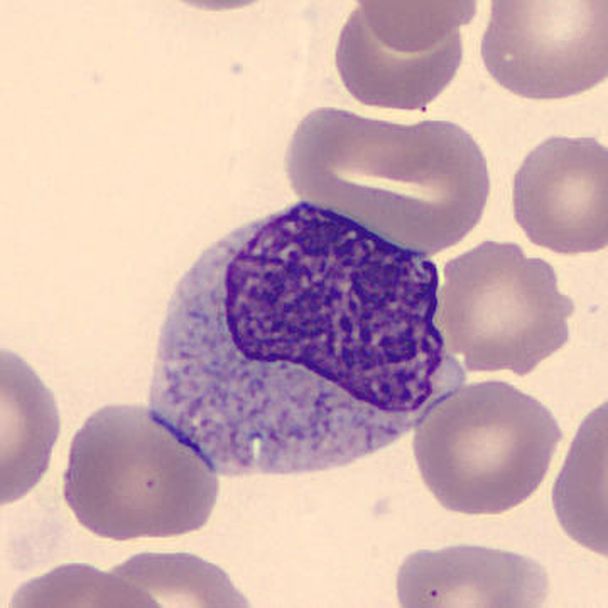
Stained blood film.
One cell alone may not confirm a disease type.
Myelocyte.